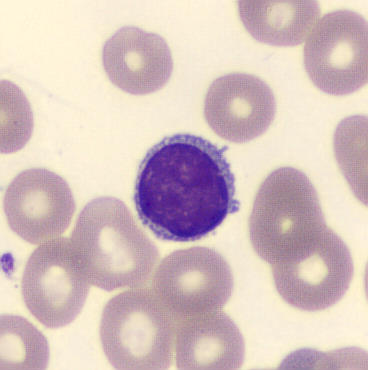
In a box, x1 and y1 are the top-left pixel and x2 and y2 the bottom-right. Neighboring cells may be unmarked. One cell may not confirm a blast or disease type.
Blood smear, cell morphology.
x1=131 y1=129 x2=239 y2=243: lymphocyte